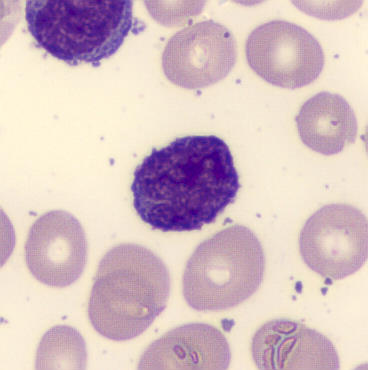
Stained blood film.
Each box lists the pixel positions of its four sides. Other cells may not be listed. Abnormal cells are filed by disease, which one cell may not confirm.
Lymphoblast: left=128, top=132, right=242, bottom=233